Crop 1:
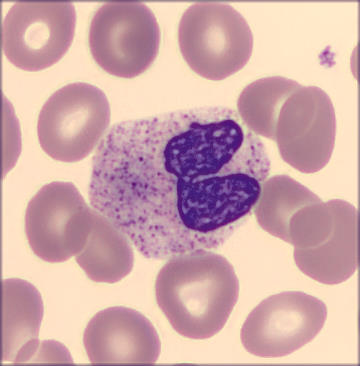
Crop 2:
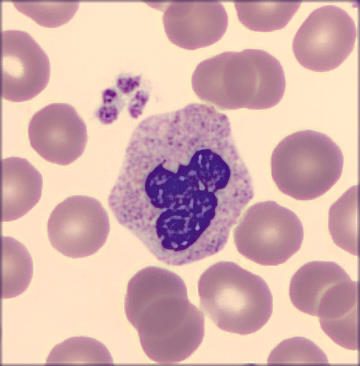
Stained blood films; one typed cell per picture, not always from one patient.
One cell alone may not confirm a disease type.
Crop 1: neutrophil
Crop 2: neutrophil